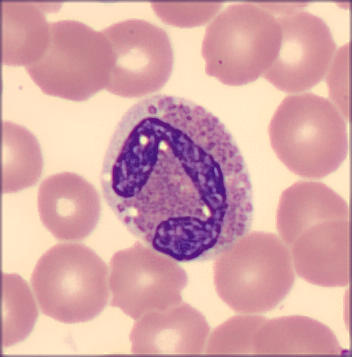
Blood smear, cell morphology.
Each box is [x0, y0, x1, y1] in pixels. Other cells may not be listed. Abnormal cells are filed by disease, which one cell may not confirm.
Eosinophil: [98, 95, 254, 263]